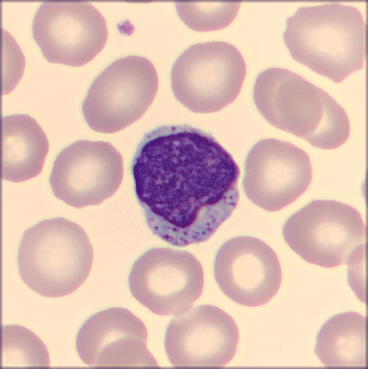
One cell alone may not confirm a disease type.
Microscope photo of a blood film.
Large granular lymphocyte.